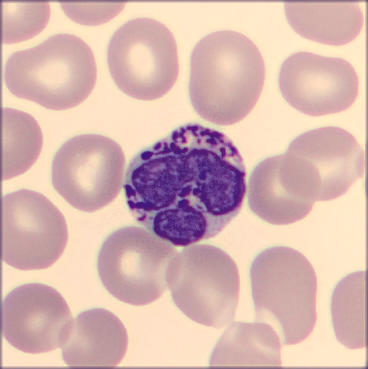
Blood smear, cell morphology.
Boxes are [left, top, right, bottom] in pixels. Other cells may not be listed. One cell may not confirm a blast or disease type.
[122, 121, 248, 248]: basophil